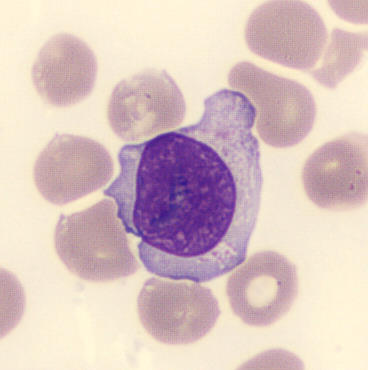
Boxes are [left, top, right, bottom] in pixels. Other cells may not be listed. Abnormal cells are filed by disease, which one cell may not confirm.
Peripheral blood smear.
[110, 92, 264, 286]: hyperbasophilic/activated lymphocyte